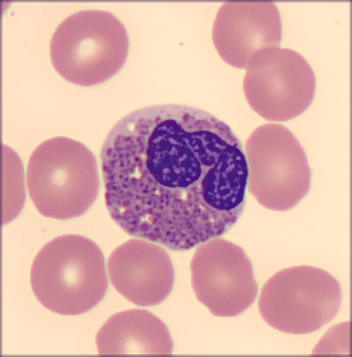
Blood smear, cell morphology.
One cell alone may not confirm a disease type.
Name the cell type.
Eosinophil.